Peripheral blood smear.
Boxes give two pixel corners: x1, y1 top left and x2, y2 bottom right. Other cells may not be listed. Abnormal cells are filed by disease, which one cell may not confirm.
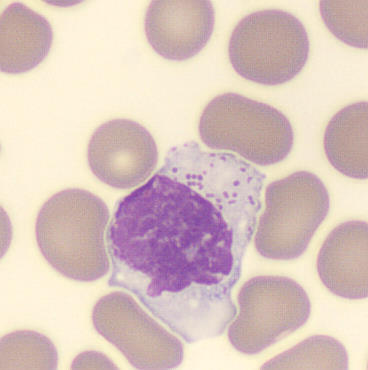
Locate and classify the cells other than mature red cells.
Large granular lymphocyte: x1=102 y1=138 x2=259 y2=342